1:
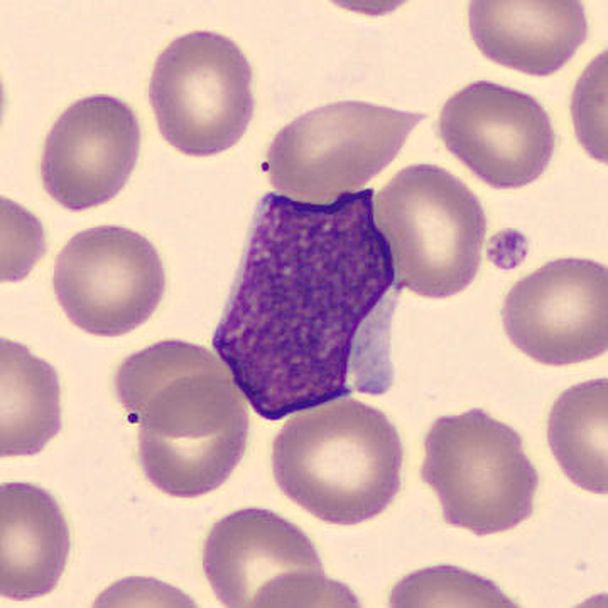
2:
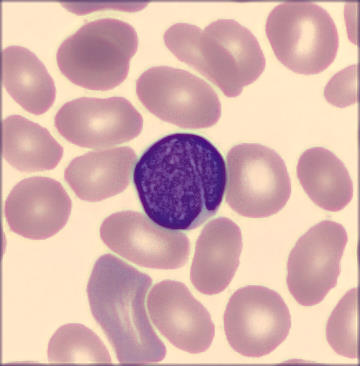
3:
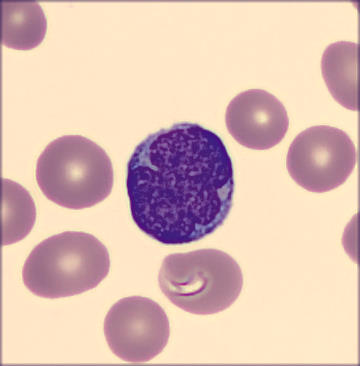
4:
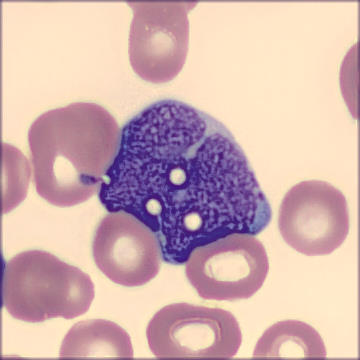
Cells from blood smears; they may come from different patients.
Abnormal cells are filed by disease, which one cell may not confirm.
1: undifferentiated blast
2: lymphoblast
3: follicular lymphoma cell
4: undifferentiated blast